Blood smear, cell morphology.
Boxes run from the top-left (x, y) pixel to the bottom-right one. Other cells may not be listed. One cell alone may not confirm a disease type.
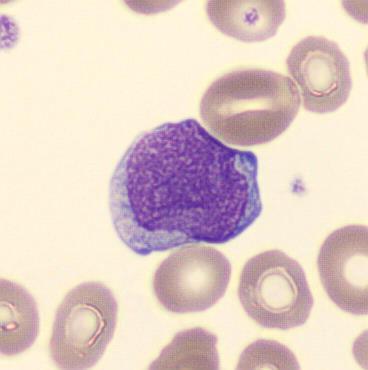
(105, 116) to (265, 259): monoblast